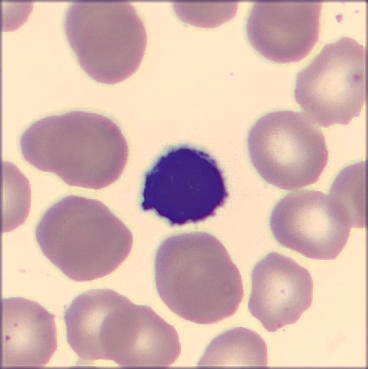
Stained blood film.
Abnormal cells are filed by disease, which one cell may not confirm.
This is a lymphocyte.